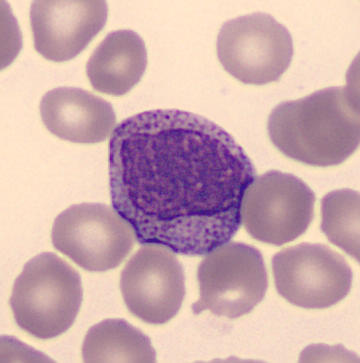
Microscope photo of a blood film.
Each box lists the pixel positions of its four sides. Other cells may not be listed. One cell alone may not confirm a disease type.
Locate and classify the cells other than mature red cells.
Myelocyte: left=106, top=104, right=256, bottom=255